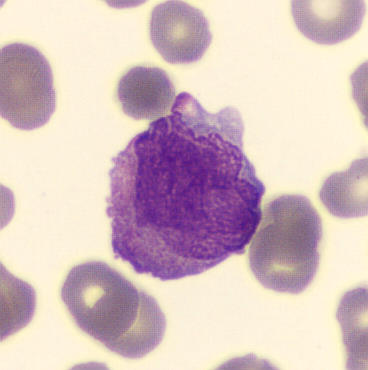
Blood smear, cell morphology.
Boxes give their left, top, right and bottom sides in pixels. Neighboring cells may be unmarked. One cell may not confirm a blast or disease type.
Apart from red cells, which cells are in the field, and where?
Acute promyelocytic leukemia (AML-M3) cell: left=103, top=93, right=266, bottom=282